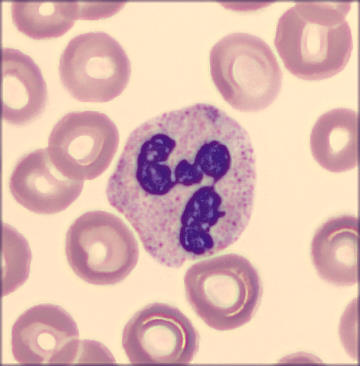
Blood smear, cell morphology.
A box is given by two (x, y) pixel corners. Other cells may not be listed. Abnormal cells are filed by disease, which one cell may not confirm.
(106, 102)-(257, 268): neutrophil